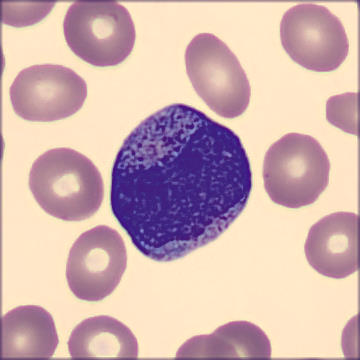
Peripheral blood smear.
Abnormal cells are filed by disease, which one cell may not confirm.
The cell is an acute promyelocytic leukemia (AML-M3) cell.